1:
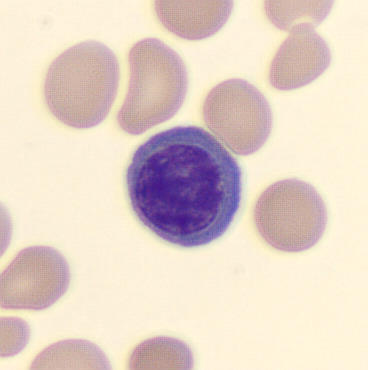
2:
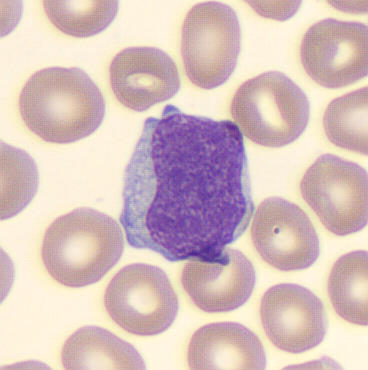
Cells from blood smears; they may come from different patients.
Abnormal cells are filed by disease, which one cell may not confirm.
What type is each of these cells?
1: erythroblast
2: mantle cell lymphoma cell